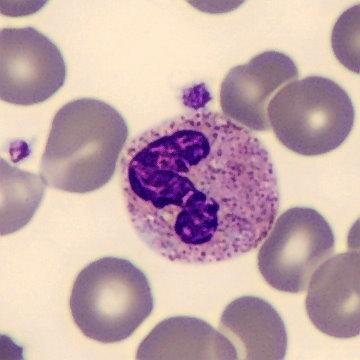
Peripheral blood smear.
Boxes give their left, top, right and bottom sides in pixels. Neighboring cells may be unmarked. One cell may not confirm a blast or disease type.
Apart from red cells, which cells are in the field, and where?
Neutrophil: left=120, top=97, right=280, bottom=267